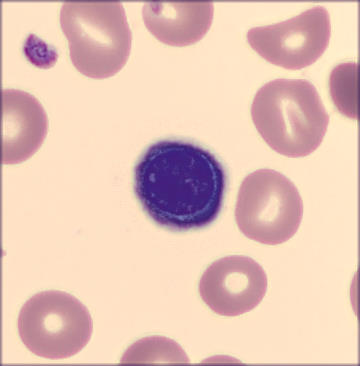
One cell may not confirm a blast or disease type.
Stained blood film.
Erythroblast.